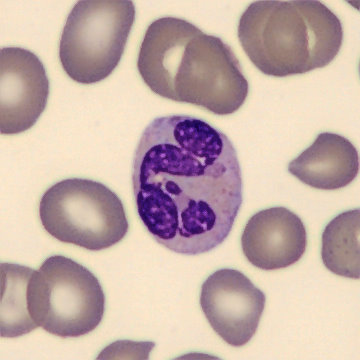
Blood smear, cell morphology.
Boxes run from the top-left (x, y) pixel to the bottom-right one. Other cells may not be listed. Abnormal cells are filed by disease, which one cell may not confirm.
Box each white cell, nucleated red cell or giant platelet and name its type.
Neutrophil: (130, 112) to (246, 258)